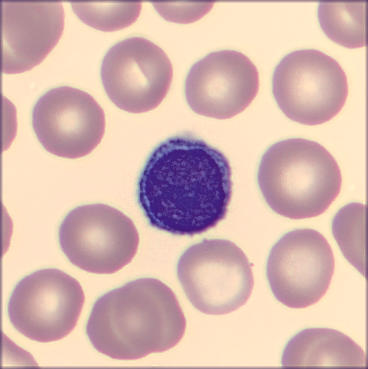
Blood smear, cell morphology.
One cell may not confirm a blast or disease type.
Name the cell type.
Lymphocyte.